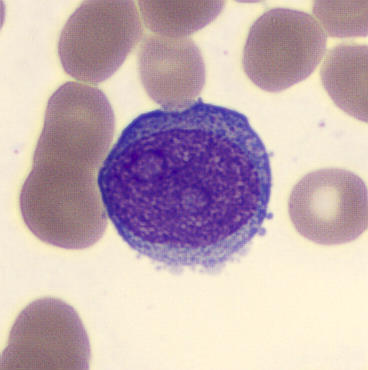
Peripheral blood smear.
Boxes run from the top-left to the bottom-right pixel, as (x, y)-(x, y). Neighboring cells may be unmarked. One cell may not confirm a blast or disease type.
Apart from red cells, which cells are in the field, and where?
Monoblast: (94, 95)-(276, 277)